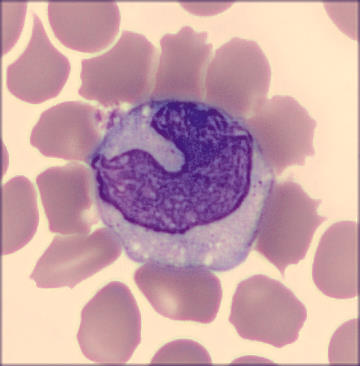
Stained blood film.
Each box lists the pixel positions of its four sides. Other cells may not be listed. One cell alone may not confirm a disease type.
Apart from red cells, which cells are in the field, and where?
Monocyte: left=87, top=91, right=276, bottom=275